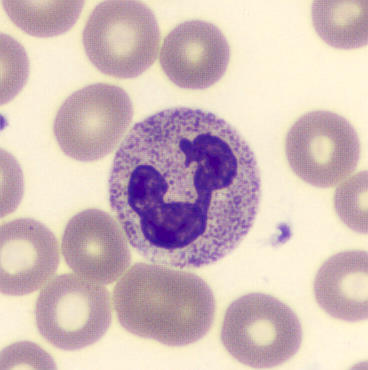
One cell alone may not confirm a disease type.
Microscope photo of a blood film.
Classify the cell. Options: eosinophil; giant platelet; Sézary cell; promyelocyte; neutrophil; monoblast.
Neutrophil.